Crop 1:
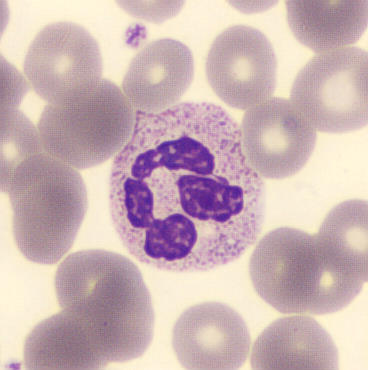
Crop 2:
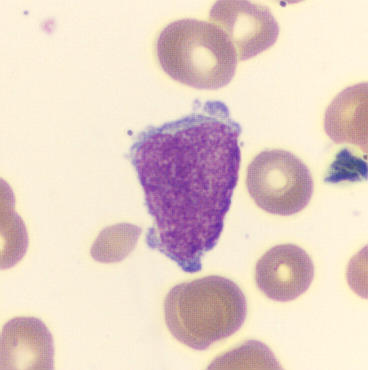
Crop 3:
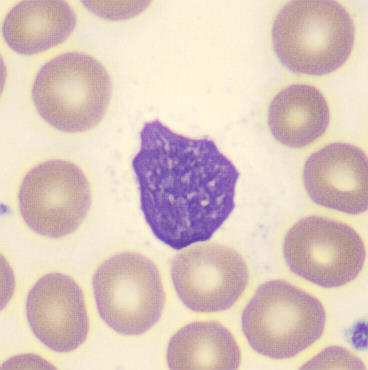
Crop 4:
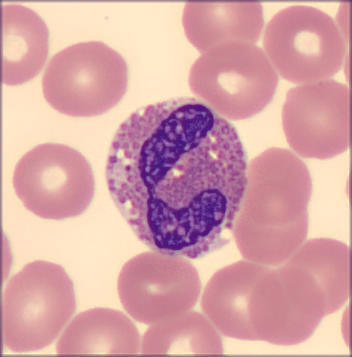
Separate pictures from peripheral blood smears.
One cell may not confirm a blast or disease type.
Crop 1: neutrophil
Crop 2: acute promyelocytic leukemia (AML-M3) cell
Crop 3: lysed cell
Crop 4: eosinophil